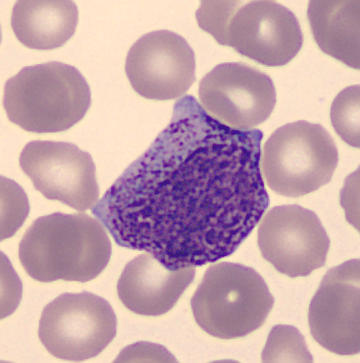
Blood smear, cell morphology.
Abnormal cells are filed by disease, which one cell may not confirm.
Promyelocyte.